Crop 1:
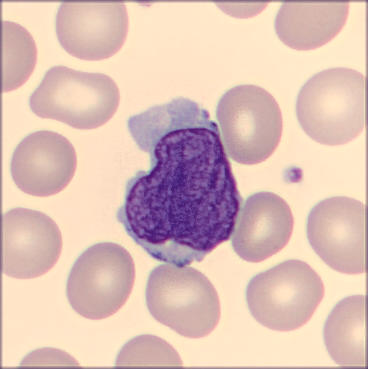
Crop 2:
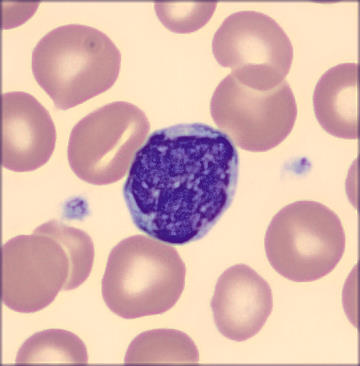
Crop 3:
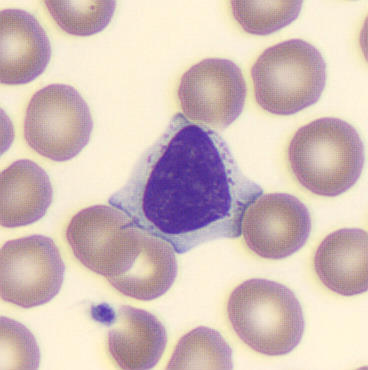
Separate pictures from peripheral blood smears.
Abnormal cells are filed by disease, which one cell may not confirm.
Crop 1: Sézary cell
Crop 2: follicular lymphoma cell
Crop 3: large granular lymphocyte